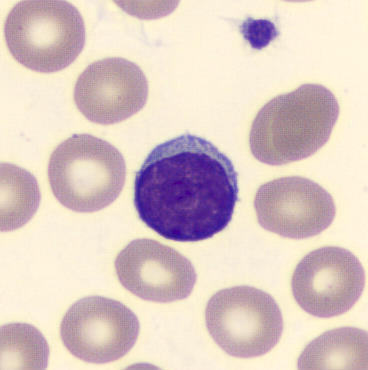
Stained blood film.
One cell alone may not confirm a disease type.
Classified as a chronic lymphocytic leukemia cell.